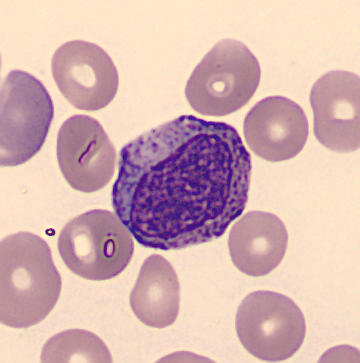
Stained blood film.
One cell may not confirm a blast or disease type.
Myelocyte.